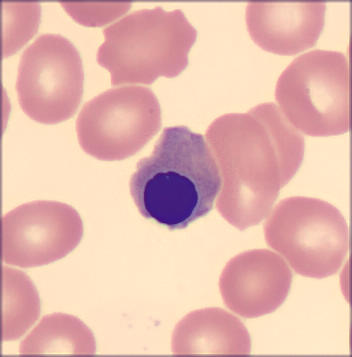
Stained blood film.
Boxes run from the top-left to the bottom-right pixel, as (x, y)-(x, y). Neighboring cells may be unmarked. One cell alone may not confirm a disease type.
Erythroblast: (129, 126)-(221, 230)